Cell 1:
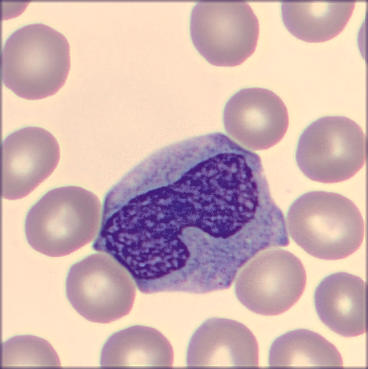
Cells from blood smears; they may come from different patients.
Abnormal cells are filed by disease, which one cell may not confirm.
Monocyte.
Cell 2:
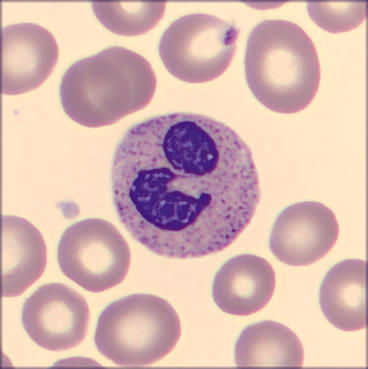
Neutrophil.
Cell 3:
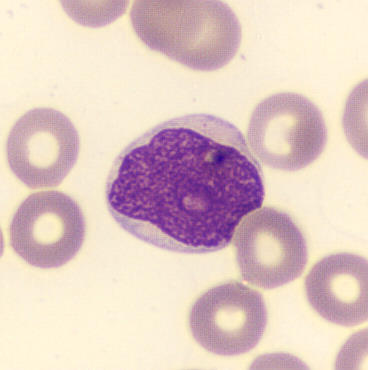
Myeloblast.
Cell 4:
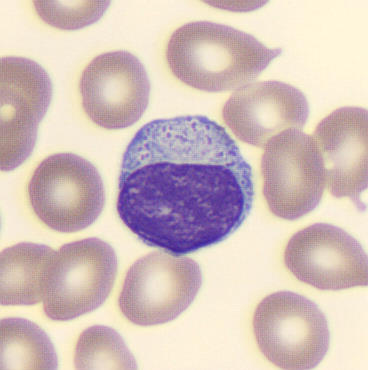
Large granular lymphocyte.
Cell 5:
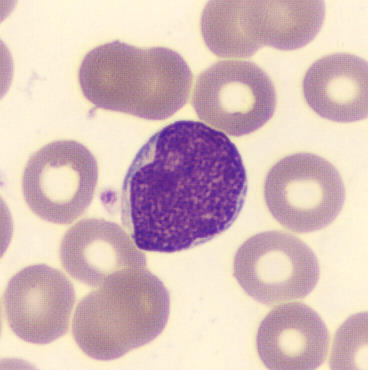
Undifferentiated blast or myeloblast (labeled differently on repeated readings).
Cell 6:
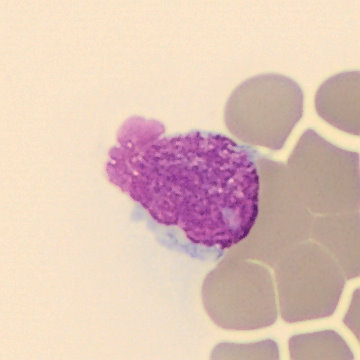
Lysed cell.